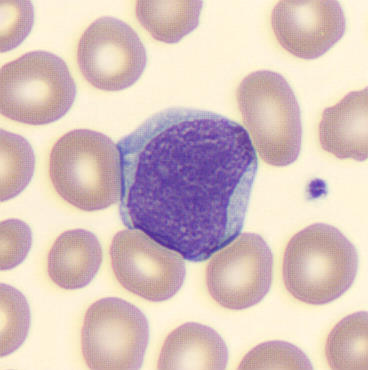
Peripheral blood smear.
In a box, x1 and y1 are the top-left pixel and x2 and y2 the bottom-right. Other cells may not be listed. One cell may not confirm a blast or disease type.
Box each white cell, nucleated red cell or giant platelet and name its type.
Mantle cell lymphoma cell: x1=114 y1=104 x2=260 y2=262